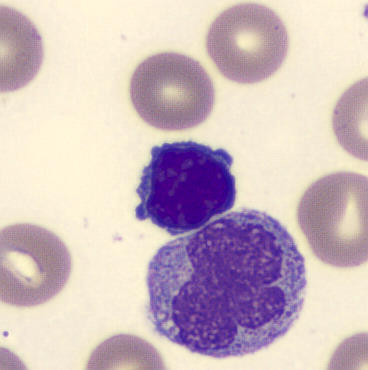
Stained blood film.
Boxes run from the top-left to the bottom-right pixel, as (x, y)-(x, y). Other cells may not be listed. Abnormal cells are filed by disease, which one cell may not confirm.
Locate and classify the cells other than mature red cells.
Lymphocyte: (133, 135)-(239, 235)
Monocyte: (145, 208)-(308, 363)